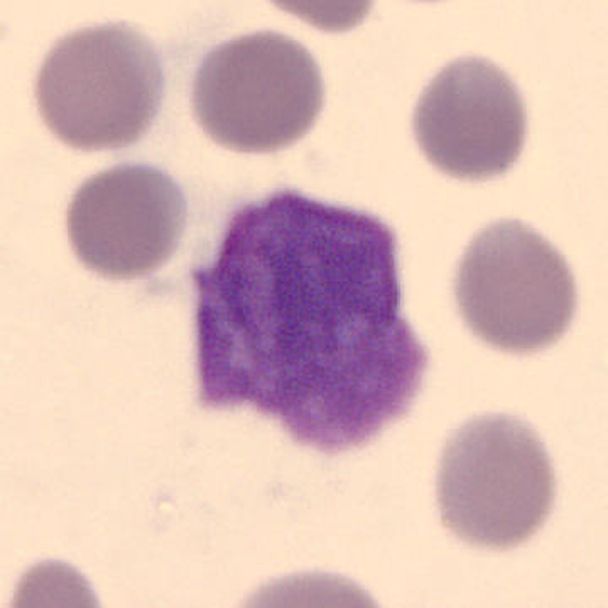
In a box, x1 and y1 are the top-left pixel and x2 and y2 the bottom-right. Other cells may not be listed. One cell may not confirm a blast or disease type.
Stained blood film.
Lysed cell: x1=186 y1=190 x2=426 y2=453